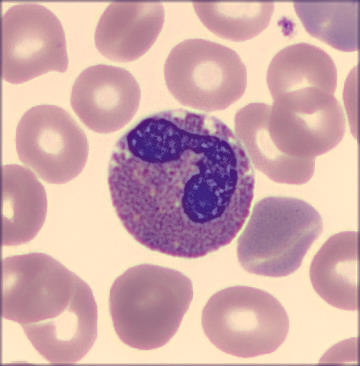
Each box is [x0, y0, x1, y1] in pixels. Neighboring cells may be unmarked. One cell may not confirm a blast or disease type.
Peripheral blood smear.
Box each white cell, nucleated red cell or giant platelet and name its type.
Eosinophil: [105, 106, 253, 257]